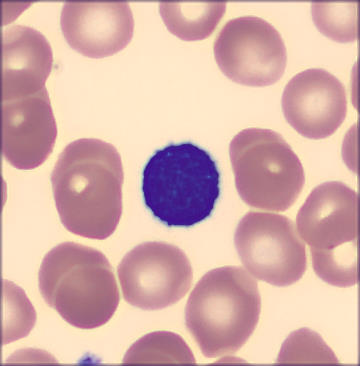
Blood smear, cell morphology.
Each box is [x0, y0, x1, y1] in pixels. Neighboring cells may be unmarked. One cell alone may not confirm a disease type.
[137, 139, 223, 227]: lymphocyte